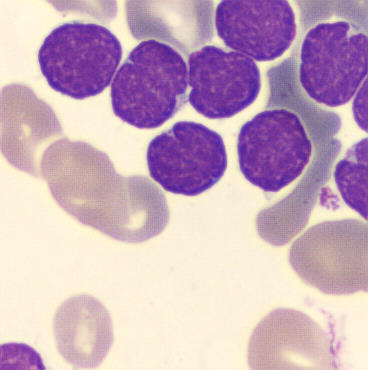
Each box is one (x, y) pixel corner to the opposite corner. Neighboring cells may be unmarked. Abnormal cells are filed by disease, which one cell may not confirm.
Peripheral blood smear.
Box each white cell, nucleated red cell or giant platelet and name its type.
7 cells are marked: follicular lymphoma cell (7).
Follicular lymphoma cell: (22, 13) to (119, 93)
Follicular lymphoma cell: (100, 39) to (177, 143)
Follicular lymphoma cell: (144, 119) to (229, 196)
Follicular lymphoma cell: (187, 45) to (261, 119)
Follicular lymphoma cell: (212, 0) to (289, 77)
Follicular lymphoma cell: (235, 108) to (317, 205)
Follicular lymphoma cell: (308, 5) to (368, 97)